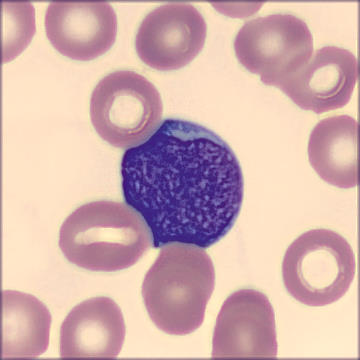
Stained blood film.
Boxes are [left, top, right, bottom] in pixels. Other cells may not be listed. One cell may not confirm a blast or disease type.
[119, 116, 247, 253]: undifferentiated blast